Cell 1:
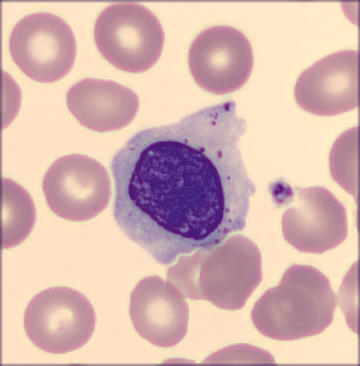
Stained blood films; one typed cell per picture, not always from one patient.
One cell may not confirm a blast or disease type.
Large granular lymphocyte.
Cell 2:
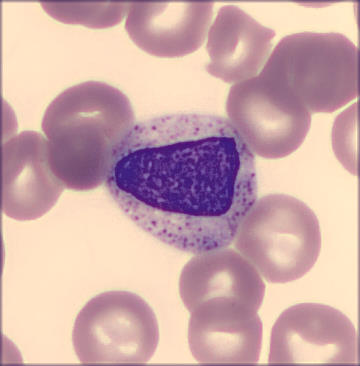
Metamyelocyte.